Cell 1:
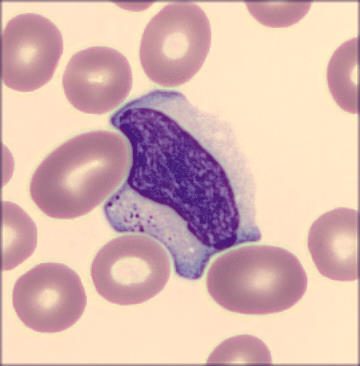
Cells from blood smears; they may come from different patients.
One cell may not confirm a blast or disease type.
Large granular lymphocyte.
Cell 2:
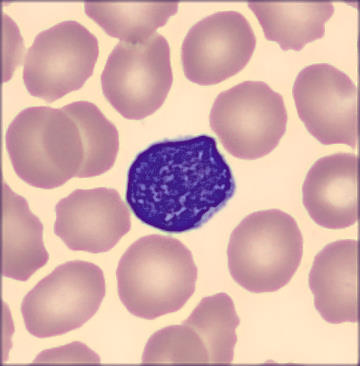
Lysed cell.
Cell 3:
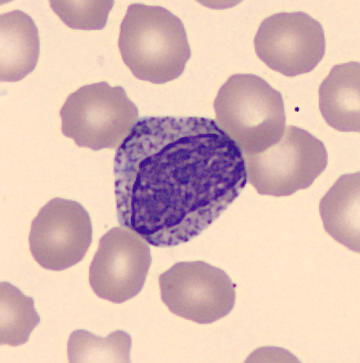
Myelocyte.
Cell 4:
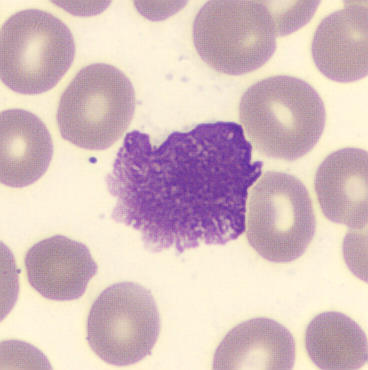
Lysed cell.